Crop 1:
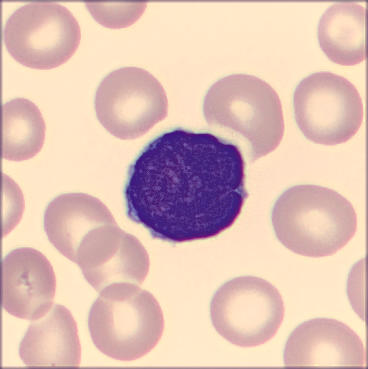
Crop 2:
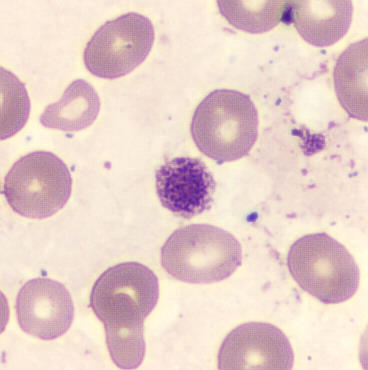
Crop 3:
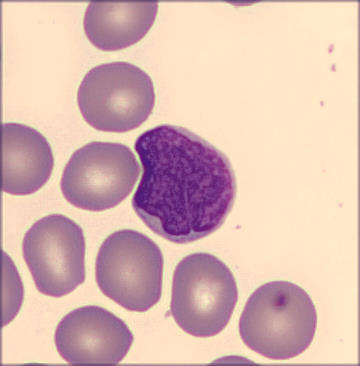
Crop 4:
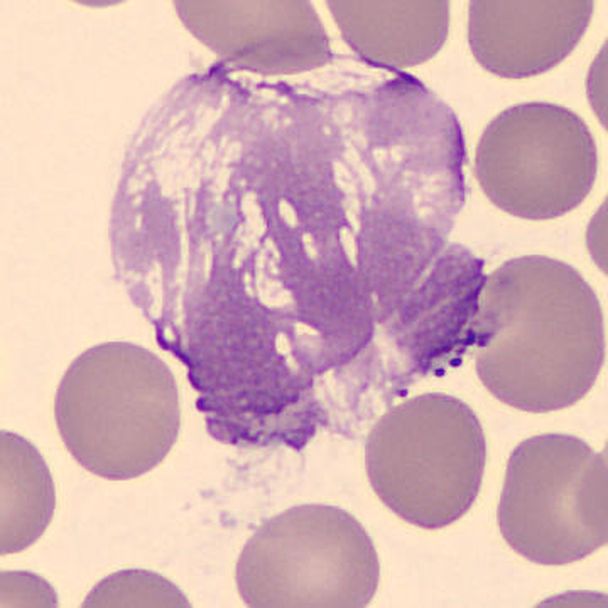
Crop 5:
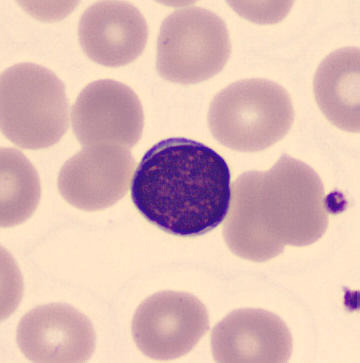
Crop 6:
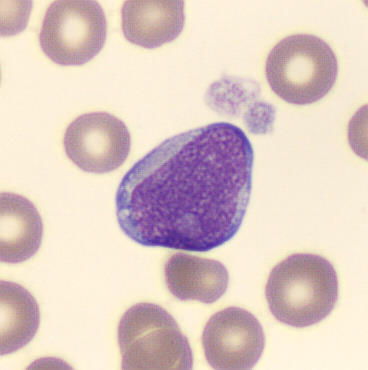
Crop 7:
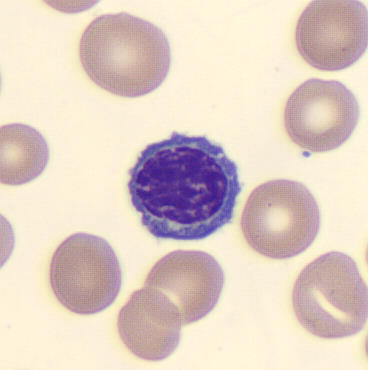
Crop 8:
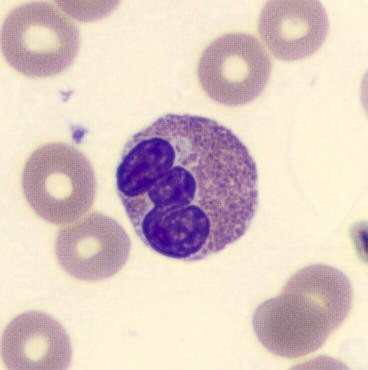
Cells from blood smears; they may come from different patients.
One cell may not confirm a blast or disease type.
Crop 1: Sézary cell
Crop 2: giant platelet
Crop 3: follicular lymphoma cell
Crop 4: lysed cell
Crop 5: chronic lymphocytic leukemia cell
Crop 6: undifferentiated blast
Crop 7: erythroblast
Crop 8: eosinophil